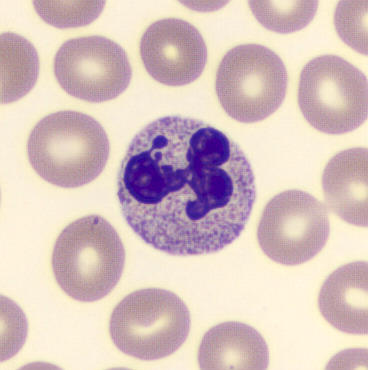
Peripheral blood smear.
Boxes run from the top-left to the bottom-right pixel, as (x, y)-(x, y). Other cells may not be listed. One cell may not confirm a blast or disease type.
(114, 113)-(260, 260): neutrophil